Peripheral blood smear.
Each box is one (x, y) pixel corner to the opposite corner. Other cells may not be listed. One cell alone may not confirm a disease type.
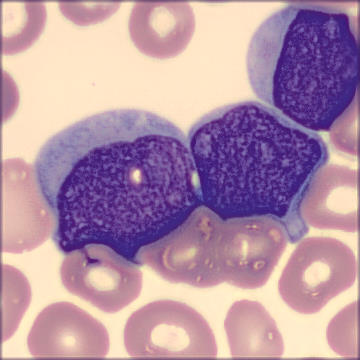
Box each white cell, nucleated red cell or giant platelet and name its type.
3 cells are marked: undifferentiated blast (3).
Undifferentiated blast: (35, 107) to (199, 270)
Undifferentiated blast: (180, 88) to (320, 237)
Undifferentiated blast: (246, 3) to (358, 132)